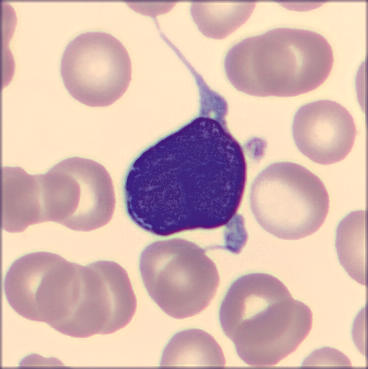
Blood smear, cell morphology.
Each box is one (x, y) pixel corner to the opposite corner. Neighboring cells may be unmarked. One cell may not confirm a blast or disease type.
Sézary cell: (123, 116) to (246, 236)